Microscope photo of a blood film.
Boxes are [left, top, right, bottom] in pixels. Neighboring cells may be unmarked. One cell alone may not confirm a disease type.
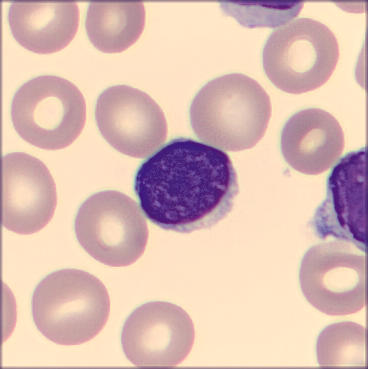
Chronic lymphocytic leukemia cell: [132, 135, 239, 234]